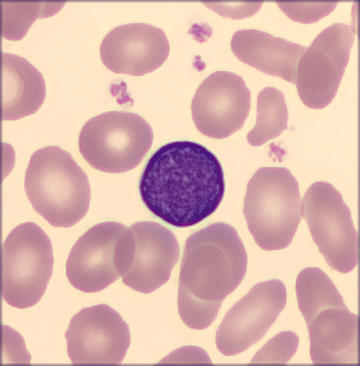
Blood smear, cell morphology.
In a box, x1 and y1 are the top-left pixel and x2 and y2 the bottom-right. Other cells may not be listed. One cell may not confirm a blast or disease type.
Lymphoblast: x1=137 y1=138 x2=226 y2=227